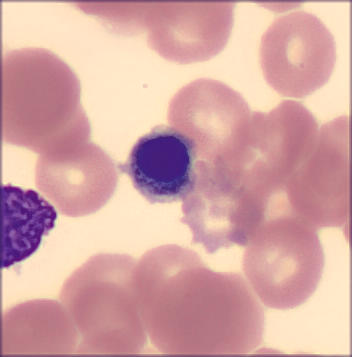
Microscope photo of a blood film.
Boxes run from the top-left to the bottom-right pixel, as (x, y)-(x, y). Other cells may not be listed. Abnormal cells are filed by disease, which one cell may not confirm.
Erythroblast: (126, 127)-(198, 205)